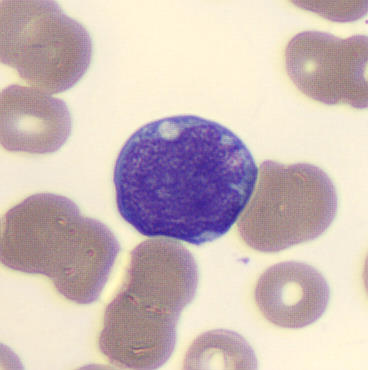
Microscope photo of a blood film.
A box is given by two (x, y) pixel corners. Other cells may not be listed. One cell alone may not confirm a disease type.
Myeloblast: (109, 107)-(260, 250)